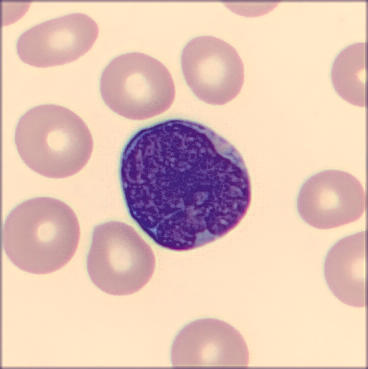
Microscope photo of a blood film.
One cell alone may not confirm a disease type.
Cell type: lymphoblast.